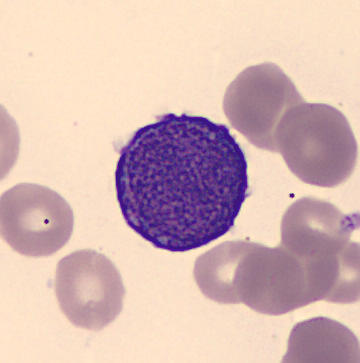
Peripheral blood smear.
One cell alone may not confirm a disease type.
Acute promyelocytic leukemia (AML-M3) cell.